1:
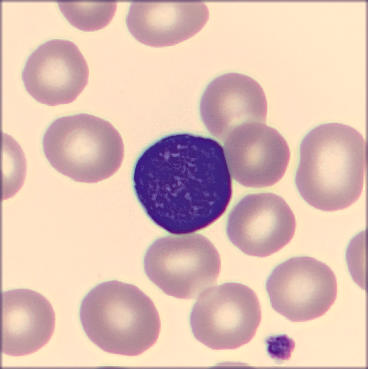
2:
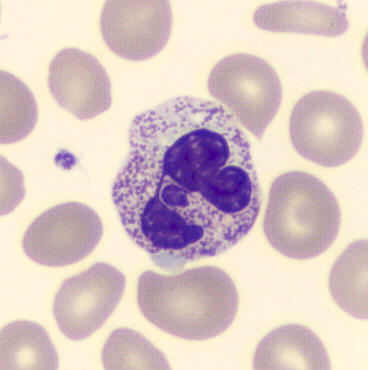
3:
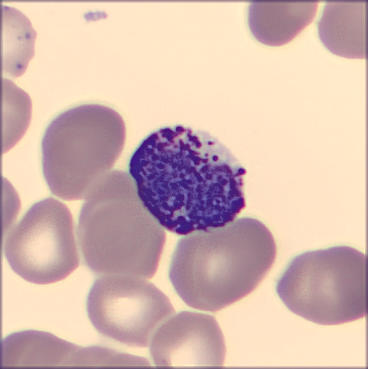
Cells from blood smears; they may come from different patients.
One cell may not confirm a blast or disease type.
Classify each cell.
1: lymphoblast
2: neutrophil
3: basophil